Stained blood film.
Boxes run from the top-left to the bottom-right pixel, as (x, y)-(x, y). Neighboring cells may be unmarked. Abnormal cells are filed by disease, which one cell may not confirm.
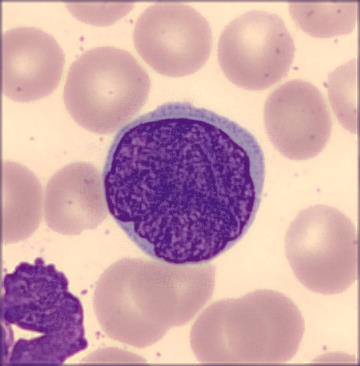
(0, 256)-(86, 365): Sézary cell
(101, 102)-(265, 265): Sézary cell